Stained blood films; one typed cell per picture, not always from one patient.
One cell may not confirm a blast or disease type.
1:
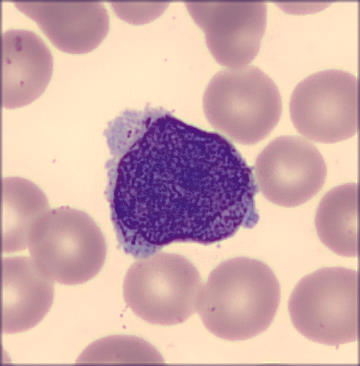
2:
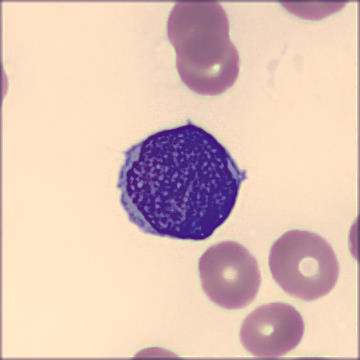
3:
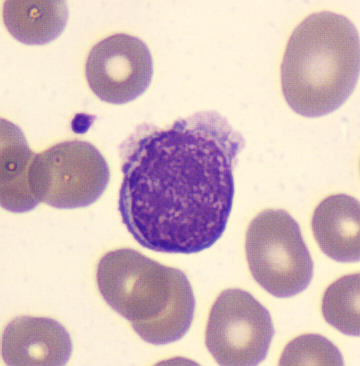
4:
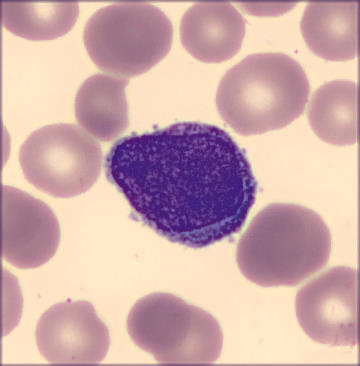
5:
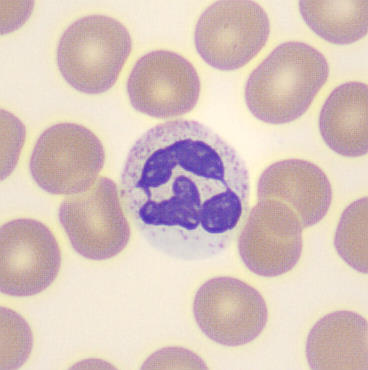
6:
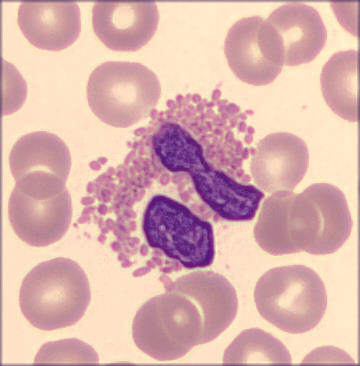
1: acute promyelocytic leukemia (AML-M3) cell
2: undifferentiated blast
3: mantle cell lymphoma cell
4: acute promyelocytic leukemia (AML-M3) cell
5: neutrophil
6: lysed cell